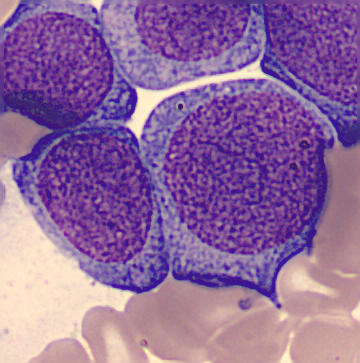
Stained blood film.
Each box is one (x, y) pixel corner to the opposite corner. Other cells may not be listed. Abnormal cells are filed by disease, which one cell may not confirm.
(15, 115) to (143, 276): monoblast
(153, 88) to (360, 285): monoblast